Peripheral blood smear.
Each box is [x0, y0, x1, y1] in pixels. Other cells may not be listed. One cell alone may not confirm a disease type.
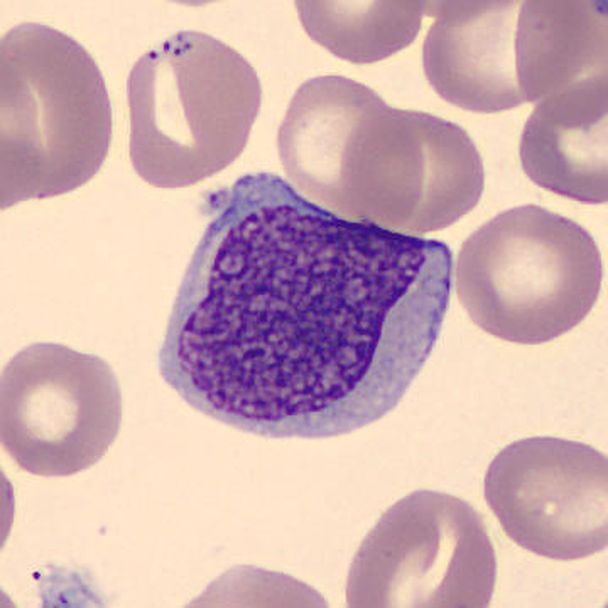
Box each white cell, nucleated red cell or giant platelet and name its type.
Myeloblast: [156, 171, 456, 443]